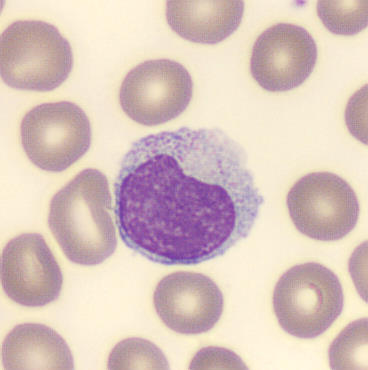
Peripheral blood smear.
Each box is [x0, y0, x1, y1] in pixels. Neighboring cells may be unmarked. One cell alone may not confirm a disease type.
Large granular lymphocyte: [109, 122, 263, 269]